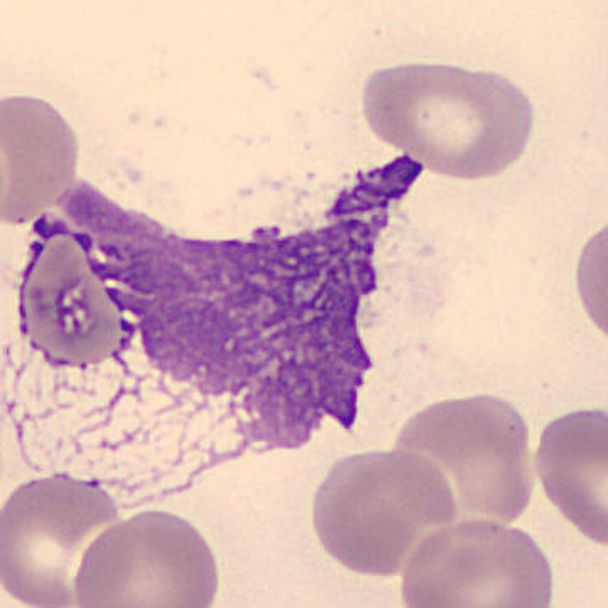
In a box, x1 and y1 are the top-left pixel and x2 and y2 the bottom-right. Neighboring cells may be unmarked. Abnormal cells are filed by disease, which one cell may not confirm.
Peripheral blood smear.
Lysed cell: x1=19 y1=189 x2=423 y2=457